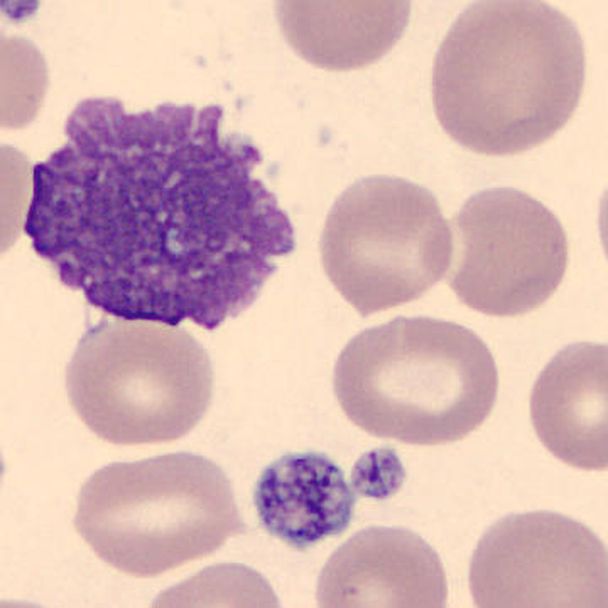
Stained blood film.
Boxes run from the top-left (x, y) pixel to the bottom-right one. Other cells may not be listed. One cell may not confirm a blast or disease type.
(31, 97) to (303, 341): lysed cell